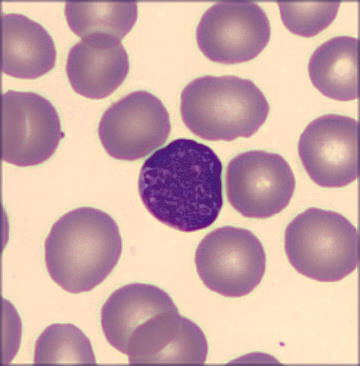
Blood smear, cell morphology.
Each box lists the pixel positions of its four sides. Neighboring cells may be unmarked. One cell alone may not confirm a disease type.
Follicular lymphoma cell: left=136, top=136, right=224, bottom=233